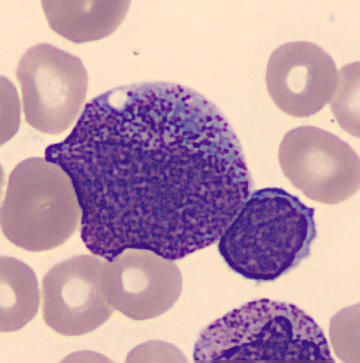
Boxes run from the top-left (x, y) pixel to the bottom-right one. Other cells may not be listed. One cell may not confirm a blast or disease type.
Peripheral blood smear.
(47, 77) to (253, 262): promyelocyte